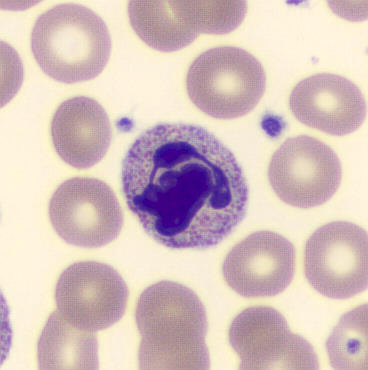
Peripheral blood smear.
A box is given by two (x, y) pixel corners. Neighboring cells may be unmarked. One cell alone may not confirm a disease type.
Neutrophil: (119, 120)-(251, 253)